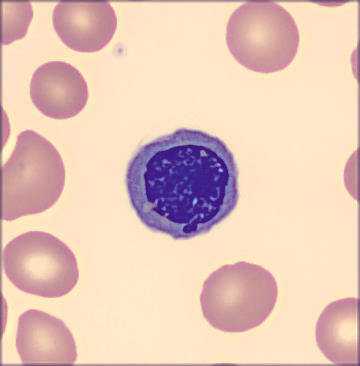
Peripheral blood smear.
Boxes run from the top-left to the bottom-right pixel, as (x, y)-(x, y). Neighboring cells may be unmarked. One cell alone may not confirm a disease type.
Erythroblast: (124, 124)-(239, 240)